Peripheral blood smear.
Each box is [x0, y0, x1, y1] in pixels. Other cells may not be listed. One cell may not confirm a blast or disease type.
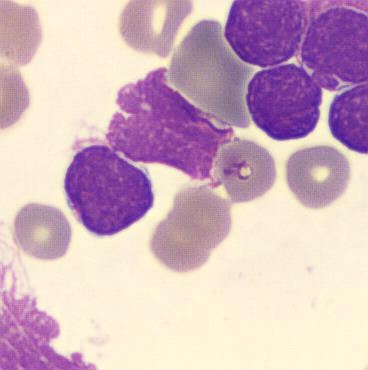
5 cells are marked: follicular lymphoma cell (4) and lysed cell (1).
[61, 138, 155, 238]: follicular lymphoma cell
[105, 72, 250, 190]: lysed cell
[226, 7, 296, 55]: follicular lymphoma cell
[243, 62, 324, 140]: follicular lymphoma cell
[301, 2, 364, 89]: follicular lymphoma cell